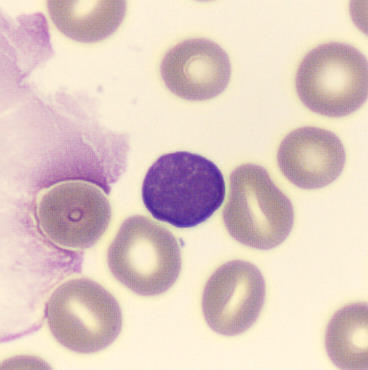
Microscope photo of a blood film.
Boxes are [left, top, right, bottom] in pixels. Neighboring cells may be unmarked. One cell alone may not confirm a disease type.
[138, 147, 227, 228]: follicular lymphoma cell